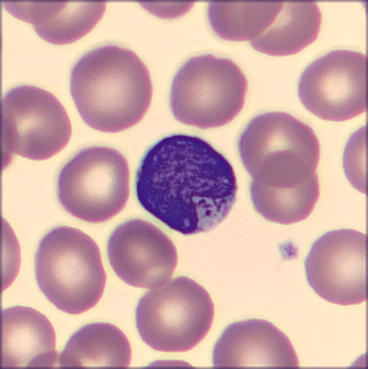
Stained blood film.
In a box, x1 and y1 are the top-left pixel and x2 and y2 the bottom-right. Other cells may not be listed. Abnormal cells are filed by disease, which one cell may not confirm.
x1=133 y1=131 x2=238 y2=235: large granular lymphocyte